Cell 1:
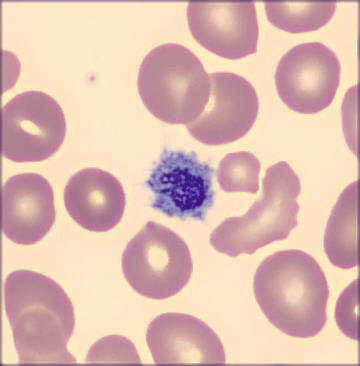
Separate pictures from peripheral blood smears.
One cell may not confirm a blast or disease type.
Giant platelet.
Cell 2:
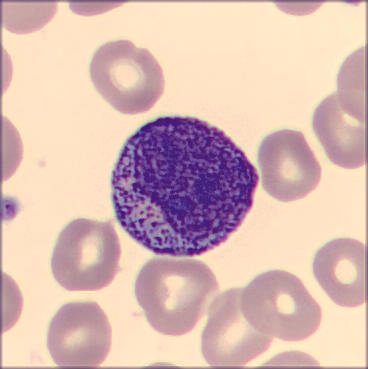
Myelocyte.